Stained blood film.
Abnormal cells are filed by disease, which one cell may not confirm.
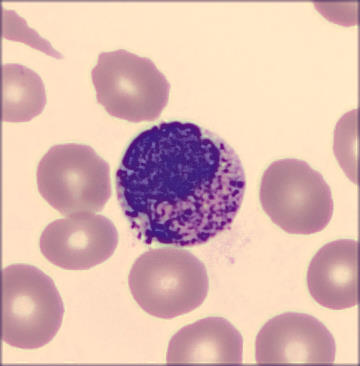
Cell type: basophil.